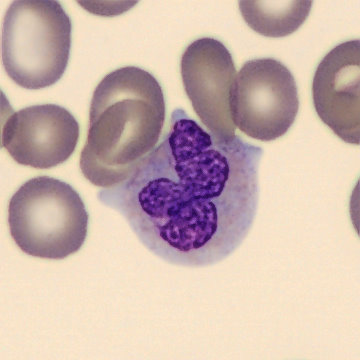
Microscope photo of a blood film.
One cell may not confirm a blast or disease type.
Neutrophil.